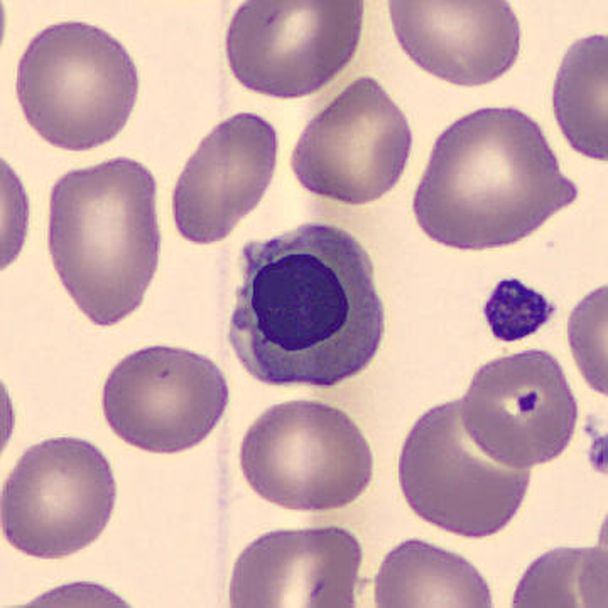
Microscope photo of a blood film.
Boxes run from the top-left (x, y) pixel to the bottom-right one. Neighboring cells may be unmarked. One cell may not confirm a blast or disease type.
Erythroblast: (228, 221) to (385, 387)